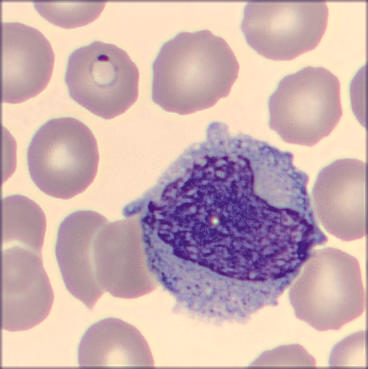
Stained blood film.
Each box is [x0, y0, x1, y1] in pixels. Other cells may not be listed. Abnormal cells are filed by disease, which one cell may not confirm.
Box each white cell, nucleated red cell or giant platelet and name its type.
Monocyte: [124, 123, 321, 329]